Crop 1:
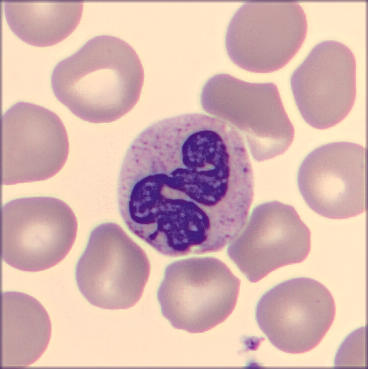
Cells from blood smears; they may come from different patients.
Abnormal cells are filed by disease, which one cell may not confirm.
Neutrophil.
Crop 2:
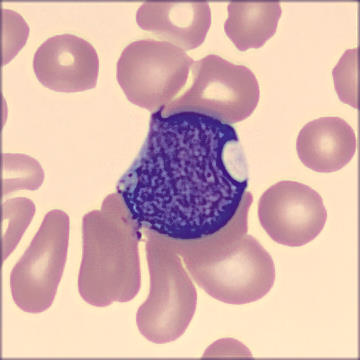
Lymphoblast.